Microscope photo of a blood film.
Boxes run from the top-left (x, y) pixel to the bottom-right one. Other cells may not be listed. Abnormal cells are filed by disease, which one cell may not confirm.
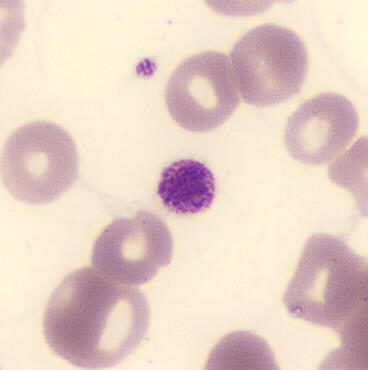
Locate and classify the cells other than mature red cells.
Giant platelet: (155, 157) to (219, 216)